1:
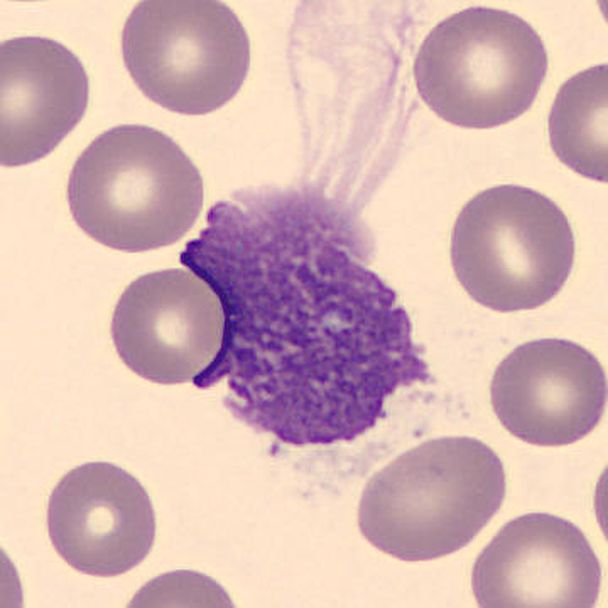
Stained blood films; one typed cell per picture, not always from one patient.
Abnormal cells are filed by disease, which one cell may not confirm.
Lysed cell.
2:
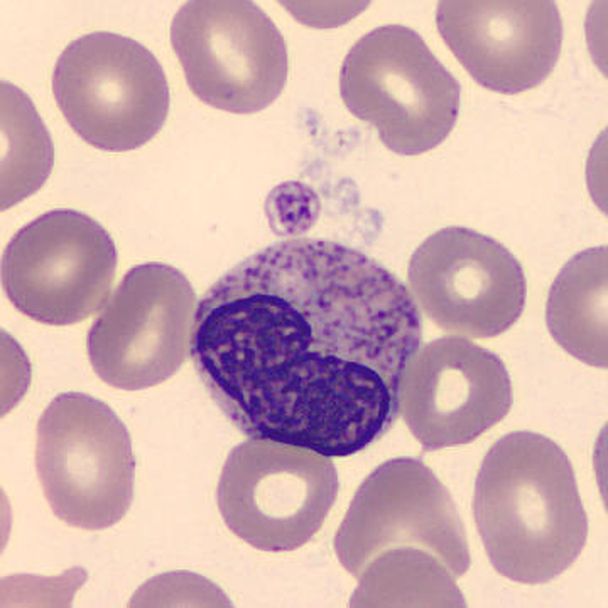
Metamyelocyte.
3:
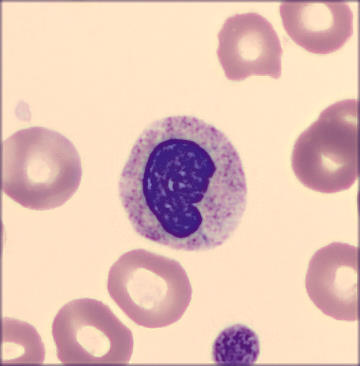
Neutrophil.